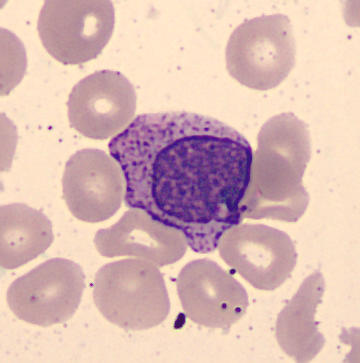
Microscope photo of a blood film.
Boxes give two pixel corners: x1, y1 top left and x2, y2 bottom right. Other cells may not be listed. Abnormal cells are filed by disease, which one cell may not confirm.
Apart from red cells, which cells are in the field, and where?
Myelocyte: x1=108 y1=105 x2=255 y2=253